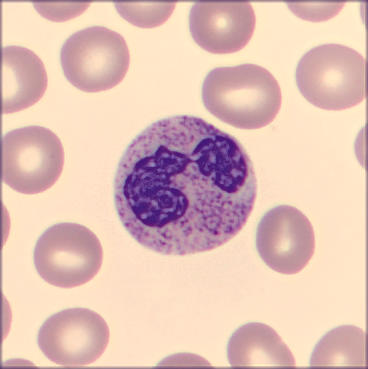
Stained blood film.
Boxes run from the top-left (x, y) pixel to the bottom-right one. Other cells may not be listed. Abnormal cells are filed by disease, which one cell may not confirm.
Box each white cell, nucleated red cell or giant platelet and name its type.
Neutrophil: (111, 114) to (258, 259)